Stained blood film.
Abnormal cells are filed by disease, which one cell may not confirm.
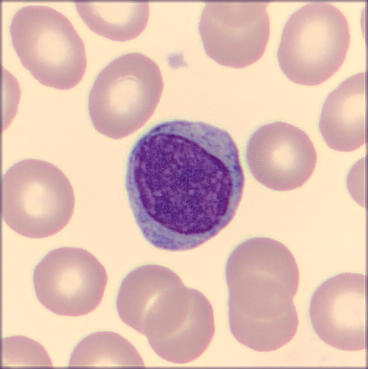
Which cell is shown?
Lymphocyte.